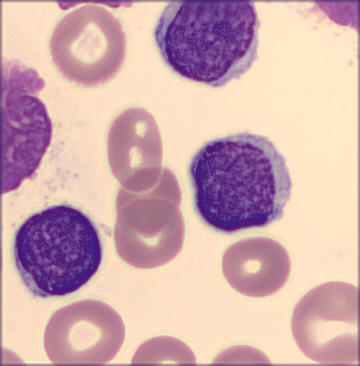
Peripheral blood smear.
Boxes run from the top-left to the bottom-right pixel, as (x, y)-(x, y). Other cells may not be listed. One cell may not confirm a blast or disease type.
3 cells are marked: chronic lymphocytic leukemia cell (3).
(10, 203)-(105, 300): chronic lymphocytic leukemia cell
(152, 0)-(260, 89): chronic lymphocytic leukemia cell
(187, 130)-(293, 236): chronic lymphocytic leukemia cell